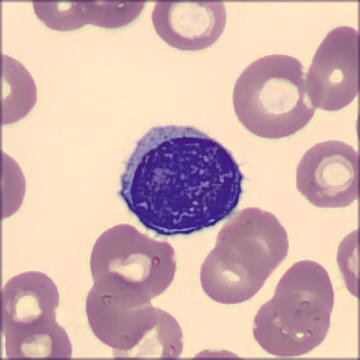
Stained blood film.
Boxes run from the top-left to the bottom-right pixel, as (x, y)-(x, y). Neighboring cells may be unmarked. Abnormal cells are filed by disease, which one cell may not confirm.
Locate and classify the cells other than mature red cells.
Mantle cell lymphoma cell: (118, 122)-(245, 237)